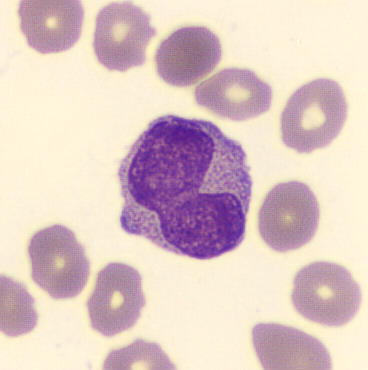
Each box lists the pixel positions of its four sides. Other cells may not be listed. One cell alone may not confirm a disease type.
Stained blood film.
left=115, top=112, right=255, bottom=262: acute promyelocytic leukemia (AML-M3) cell